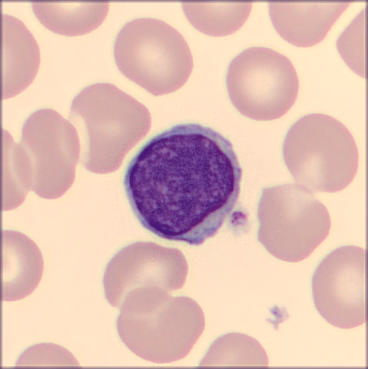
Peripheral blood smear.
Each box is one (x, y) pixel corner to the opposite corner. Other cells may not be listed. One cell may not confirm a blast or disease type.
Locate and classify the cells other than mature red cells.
Lymphocyte: (125, 121) to (242, 247)